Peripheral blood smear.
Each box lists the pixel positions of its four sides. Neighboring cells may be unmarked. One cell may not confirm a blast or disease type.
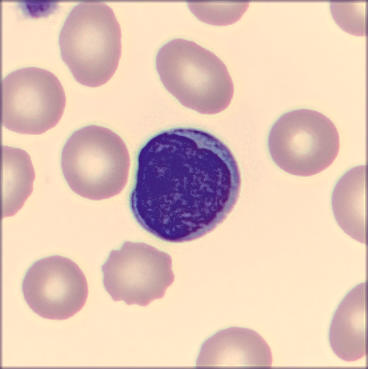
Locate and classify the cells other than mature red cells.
Chronic lymphocytic leukemia cell: left=129, top=124, right=241, bottom=243